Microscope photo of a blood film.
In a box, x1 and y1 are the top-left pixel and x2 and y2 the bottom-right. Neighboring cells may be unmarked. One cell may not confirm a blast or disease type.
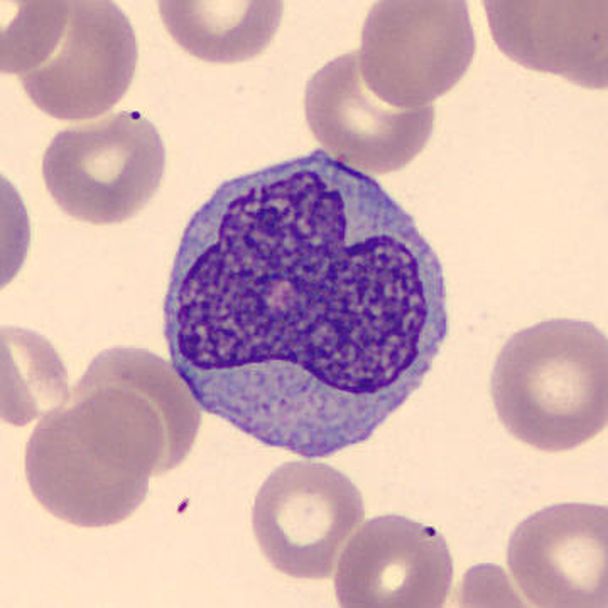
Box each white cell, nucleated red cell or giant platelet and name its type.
Monoblast: x1=160 y1=144 x2=455 y2=460